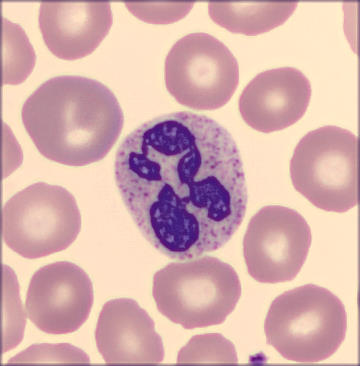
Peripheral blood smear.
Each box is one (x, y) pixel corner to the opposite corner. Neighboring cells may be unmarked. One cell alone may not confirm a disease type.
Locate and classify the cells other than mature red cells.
Neutrophil: (112, 110) to (249, 260)